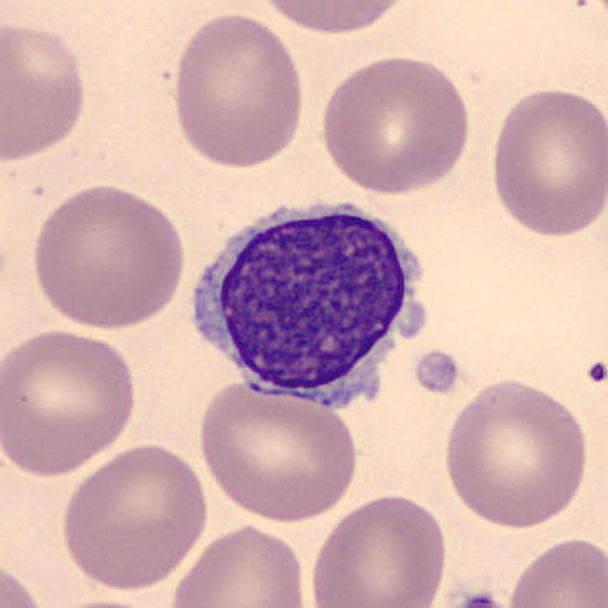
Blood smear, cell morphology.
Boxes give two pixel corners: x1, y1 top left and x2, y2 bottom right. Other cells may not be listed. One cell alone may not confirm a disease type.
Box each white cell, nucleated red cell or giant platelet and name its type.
Marginal zone lymphoma cell: x1=192 y1=201 x2=422 y2=410